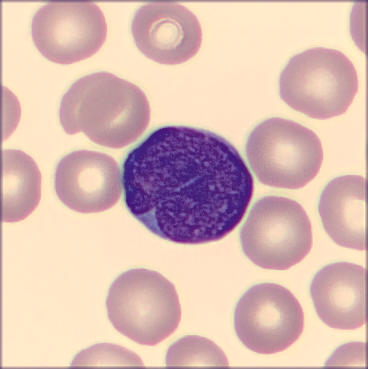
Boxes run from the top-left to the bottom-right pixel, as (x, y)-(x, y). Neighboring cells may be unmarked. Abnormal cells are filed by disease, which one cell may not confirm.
Microscope photo of a blood film.
Lymphoblast: (121, 121)-(254, 247)